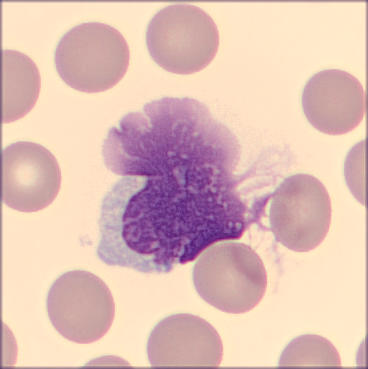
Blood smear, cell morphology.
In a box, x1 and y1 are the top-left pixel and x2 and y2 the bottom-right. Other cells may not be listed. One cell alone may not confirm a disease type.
Lysed cell: x1=95 y1=98 x2=245 y2=276